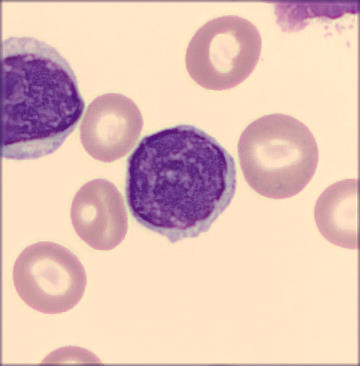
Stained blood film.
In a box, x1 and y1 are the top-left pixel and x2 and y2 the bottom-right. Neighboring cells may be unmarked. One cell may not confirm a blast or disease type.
Chronic lymphocytic leukemia cell: x1=124 y1=123 x2=236 y2=242
Chronic lymphocytic leukemia cell: x1=270 y1=0 x2=358 y2=42